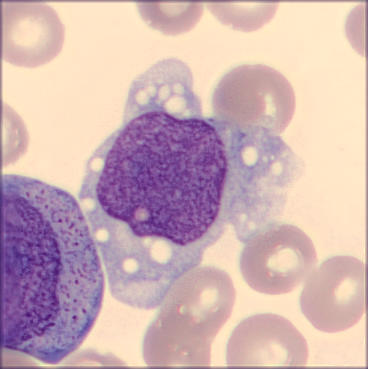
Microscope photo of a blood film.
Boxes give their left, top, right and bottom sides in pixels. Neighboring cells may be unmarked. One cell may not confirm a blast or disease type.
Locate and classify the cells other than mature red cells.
Monoblast: left=0, top=170, right=106, bottom=366
Monoblast: left=82, top=64, right=293, bottom=310